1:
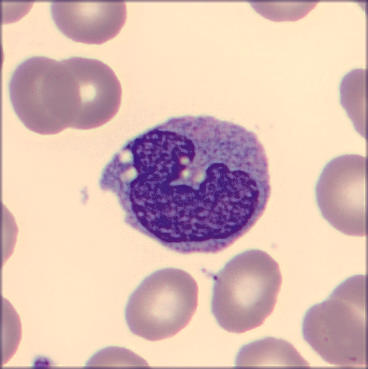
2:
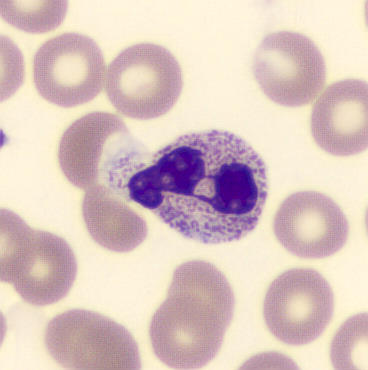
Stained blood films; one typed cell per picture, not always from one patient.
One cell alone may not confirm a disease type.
1: monocyte
2: neutrophil